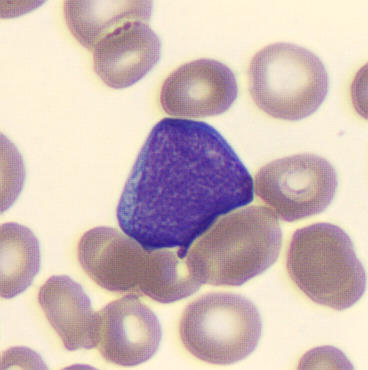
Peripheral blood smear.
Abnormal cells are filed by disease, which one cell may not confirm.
Undifferentiated blast.